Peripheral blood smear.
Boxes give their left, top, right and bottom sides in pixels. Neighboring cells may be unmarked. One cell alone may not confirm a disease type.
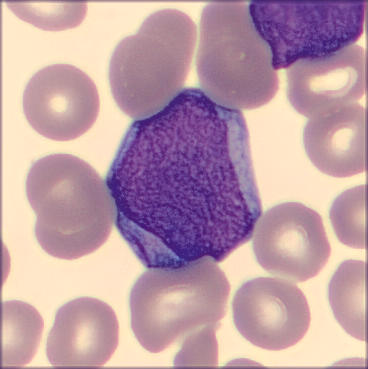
Myeloblast: left=103, top=88, right=262, bottom=272
Large granular lymphocyte: left=250, top=0, right=357, bottom=63